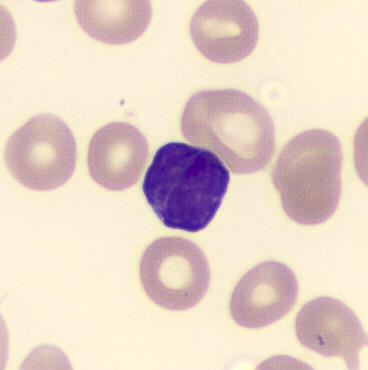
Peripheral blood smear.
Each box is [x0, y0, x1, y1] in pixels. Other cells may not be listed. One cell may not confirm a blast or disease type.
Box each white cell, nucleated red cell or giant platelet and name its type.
Lymphocyte: [142, 138, 231, 233]